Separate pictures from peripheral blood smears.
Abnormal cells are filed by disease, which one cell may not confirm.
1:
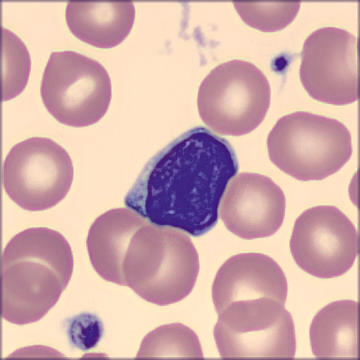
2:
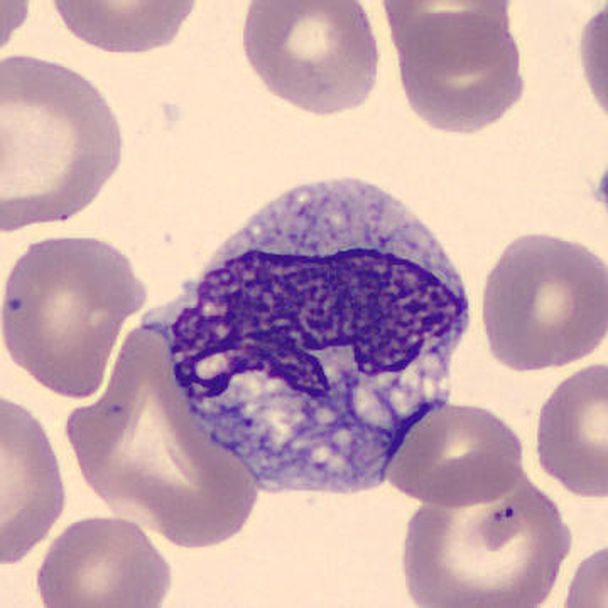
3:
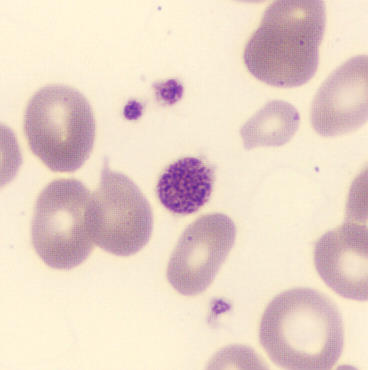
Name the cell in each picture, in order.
1: chronic lymphocytic leukemia cell
2: monocyte
3: giant platelet